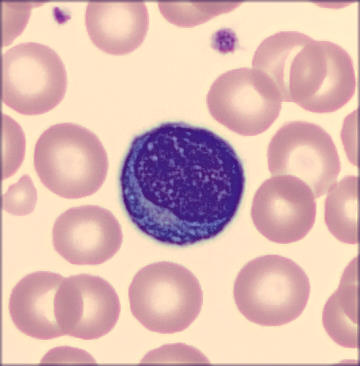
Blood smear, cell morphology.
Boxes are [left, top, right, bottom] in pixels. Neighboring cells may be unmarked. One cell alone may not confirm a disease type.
Hyperbasophilic/activated lymphocyte: [117, 119, 247, 248]